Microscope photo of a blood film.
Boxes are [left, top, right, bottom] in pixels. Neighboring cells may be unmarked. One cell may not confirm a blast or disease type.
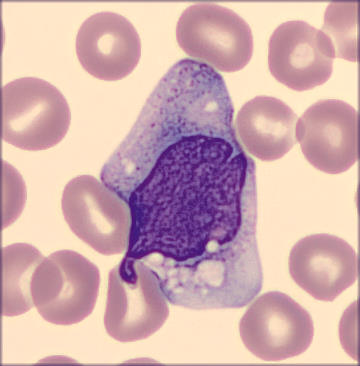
[98, 55, 257, 312]: monocyte